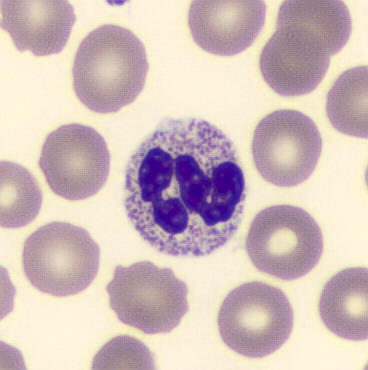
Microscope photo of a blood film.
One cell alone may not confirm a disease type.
Neutrophil.